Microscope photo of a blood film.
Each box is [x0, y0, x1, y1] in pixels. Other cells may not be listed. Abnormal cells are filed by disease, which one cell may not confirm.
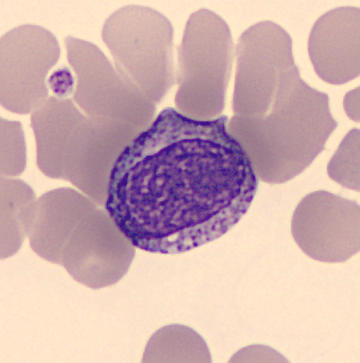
Myelocyte: [105, 105, 258, 255]